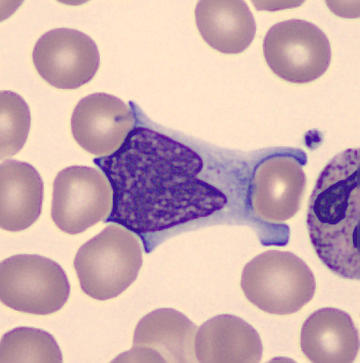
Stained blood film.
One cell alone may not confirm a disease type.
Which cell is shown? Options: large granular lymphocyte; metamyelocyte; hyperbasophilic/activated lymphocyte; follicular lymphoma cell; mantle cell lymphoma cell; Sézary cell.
Hyperbasophilic/activated lymphocyte.